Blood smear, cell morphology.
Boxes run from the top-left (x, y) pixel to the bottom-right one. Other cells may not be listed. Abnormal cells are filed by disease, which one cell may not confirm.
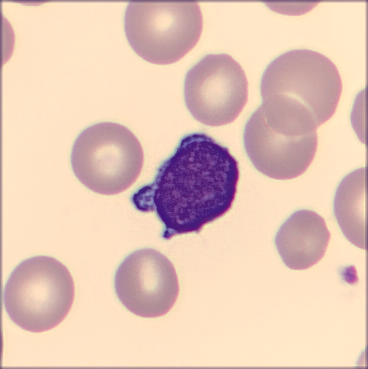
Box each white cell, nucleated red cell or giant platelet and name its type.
Chronic lymphocytic leukemia cell: (148, 130) to (239, 238)